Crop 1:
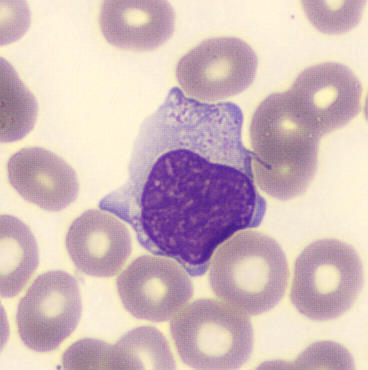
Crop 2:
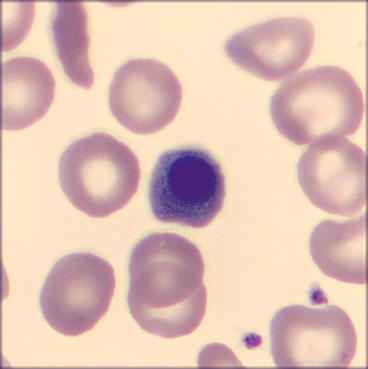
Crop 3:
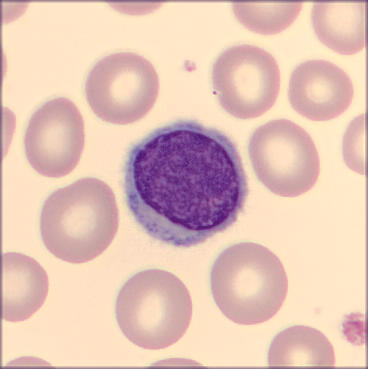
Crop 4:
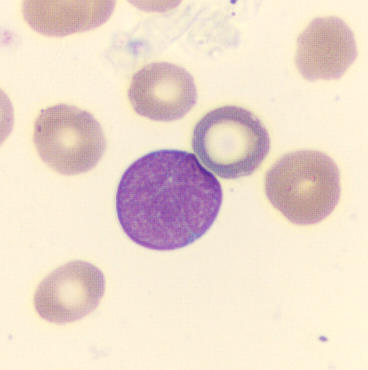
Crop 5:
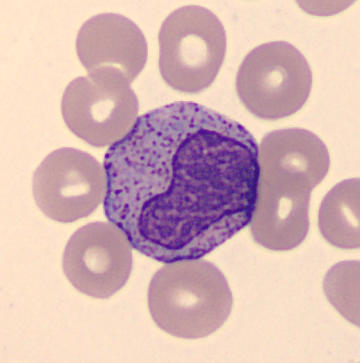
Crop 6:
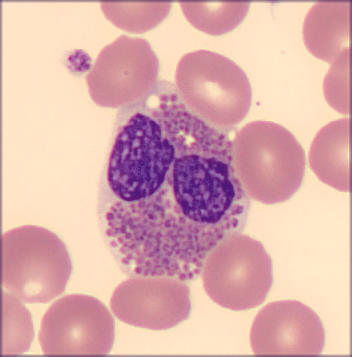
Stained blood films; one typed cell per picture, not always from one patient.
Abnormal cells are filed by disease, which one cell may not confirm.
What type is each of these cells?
Crop 1: hyperbasophilic/activated lymphocyte
Crop 2: erythroblast
Crop 3: marginal zone lymphoma cell
Crop 4: lymphoblast
Crop 5: metamyelocyte or promyelocyte (labeled differently on repeated readings)
Crop 6: eosinophil